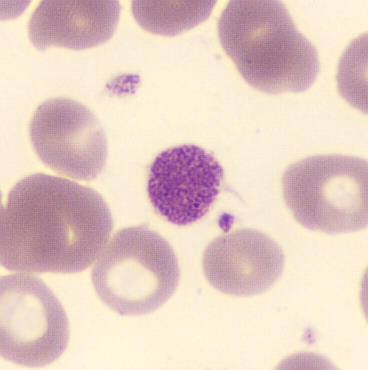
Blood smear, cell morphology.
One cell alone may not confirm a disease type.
Classified as a giant platelet.